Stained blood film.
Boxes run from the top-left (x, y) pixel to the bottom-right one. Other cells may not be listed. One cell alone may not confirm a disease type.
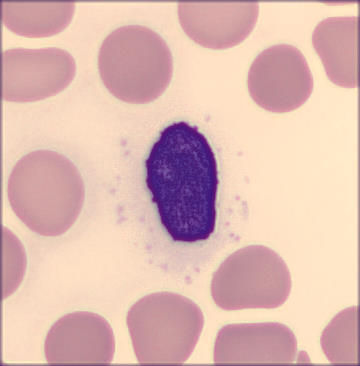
Lysed cell: (143, 118) to (218, 242)